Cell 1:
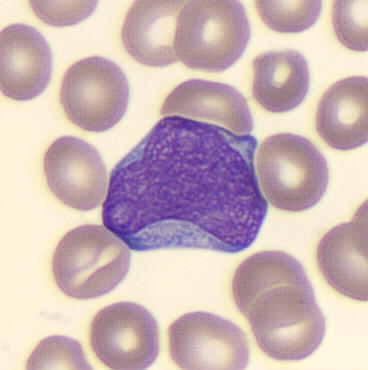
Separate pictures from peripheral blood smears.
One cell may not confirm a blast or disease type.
Myeloblast.
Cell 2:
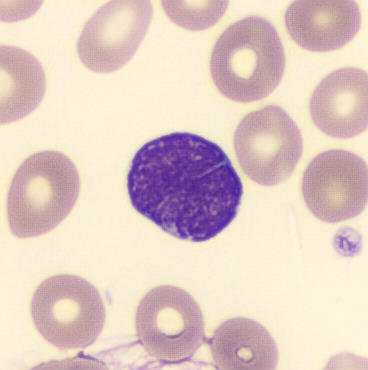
Mantle cell lymphoma cell.